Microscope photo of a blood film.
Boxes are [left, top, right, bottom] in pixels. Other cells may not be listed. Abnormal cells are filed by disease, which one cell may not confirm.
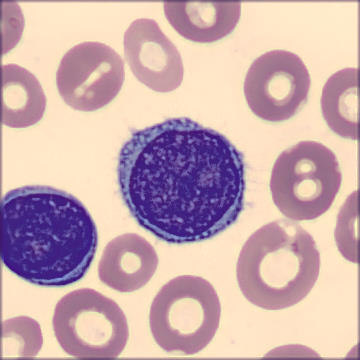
[0, 182, 100, 288]: lymphocyte
[115, 114, 249, 246]: mantle cell lymphoma cell